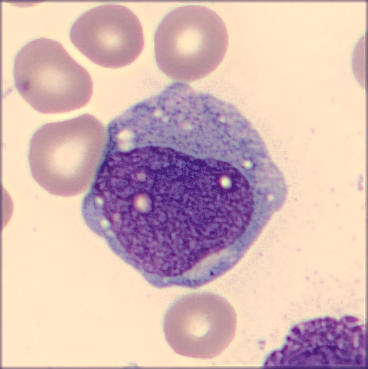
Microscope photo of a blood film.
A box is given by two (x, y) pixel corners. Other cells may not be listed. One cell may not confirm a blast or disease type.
(80, 80)-(284, 293): monoblast